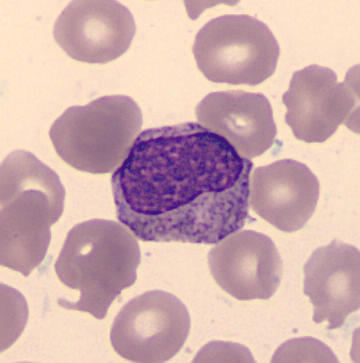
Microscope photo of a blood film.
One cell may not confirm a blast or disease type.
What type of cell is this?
Metamyelocyte.